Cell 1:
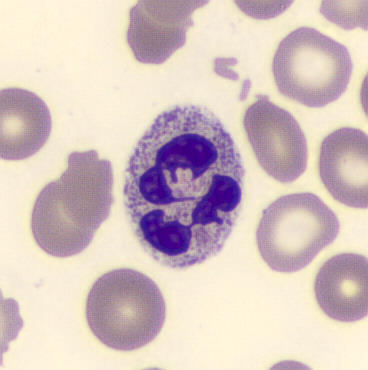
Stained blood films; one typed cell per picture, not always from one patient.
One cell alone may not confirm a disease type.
Neutrophil.
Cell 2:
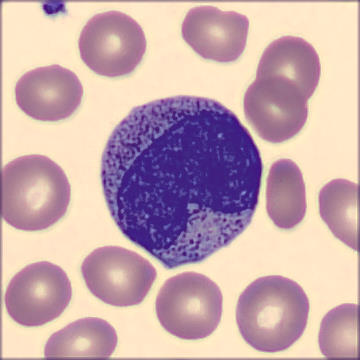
Acute promyelocytic leukemia (AML-M3) cell.
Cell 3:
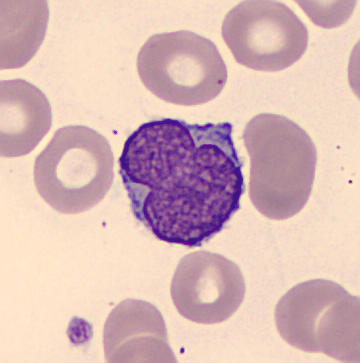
Mantle cell lymphoma cell.